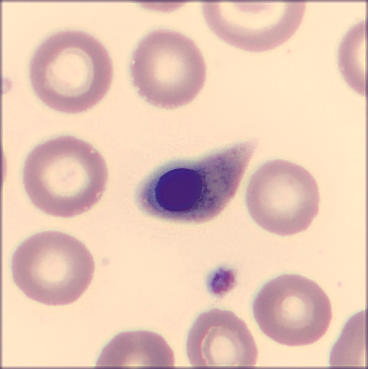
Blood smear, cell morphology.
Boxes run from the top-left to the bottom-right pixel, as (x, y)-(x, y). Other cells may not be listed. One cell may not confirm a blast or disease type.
Erythroblast: (135, 142)-(251, 223)